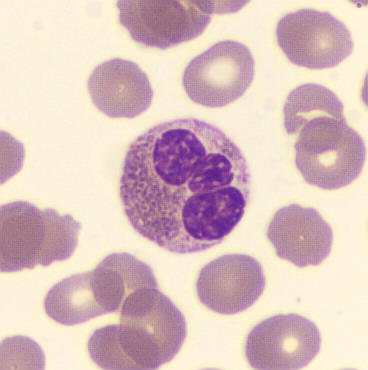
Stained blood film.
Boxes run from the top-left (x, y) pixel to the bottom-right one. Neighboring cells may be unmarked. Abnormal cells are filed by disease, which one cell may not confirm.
Eosinophil: (116, 115) to (255, 258)